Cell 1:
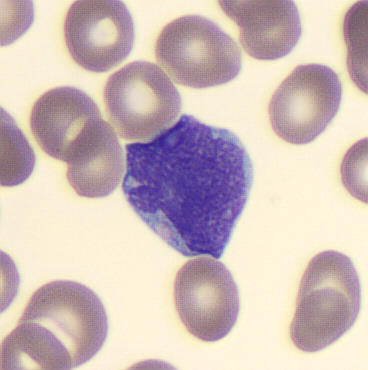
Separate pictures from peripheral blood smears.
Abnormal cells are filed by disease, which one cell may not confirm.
Myeloblast.
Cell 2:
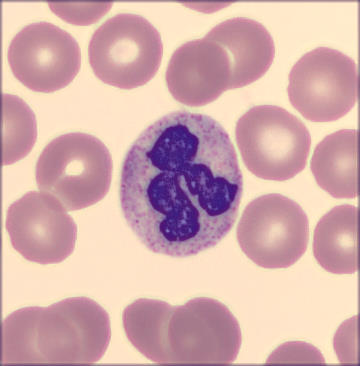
Neutrophil.